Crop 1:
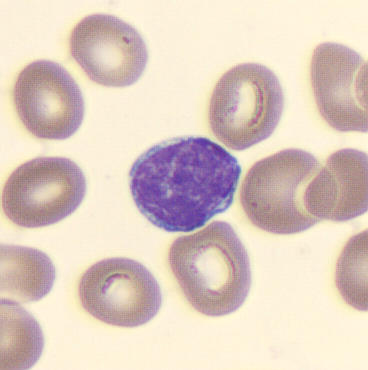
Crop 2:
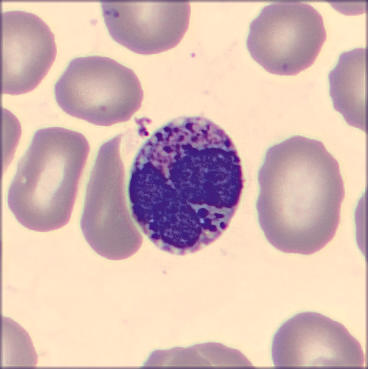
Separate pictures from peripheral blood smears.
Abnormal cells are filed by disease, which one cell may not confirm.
Crop 1: chronic lymphocytic leukemia cell
Crop 2: basophil